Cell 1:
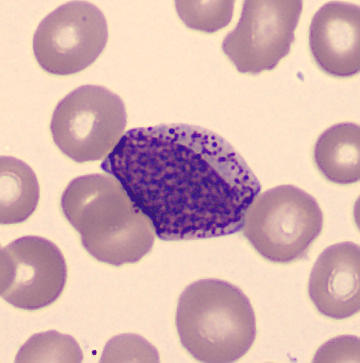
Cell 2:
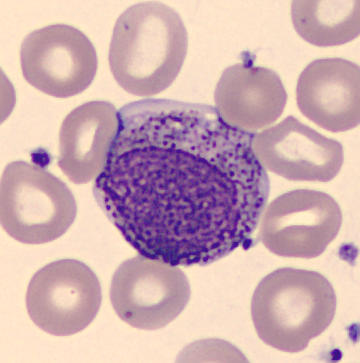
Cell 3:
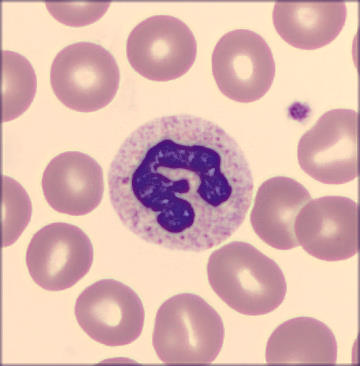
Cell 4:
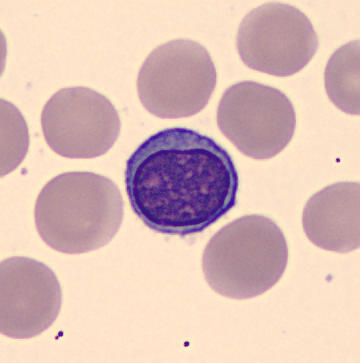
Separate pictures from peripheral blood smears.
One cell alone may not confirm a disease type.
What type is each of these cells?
Cell 1: myelocyte
Cell 2: myelocyte
Cell 3: neutrophil
Cell 4: chronic lymphocytic leukemia cell